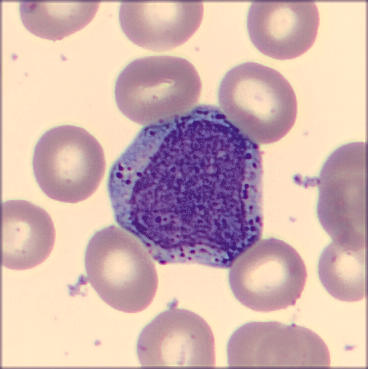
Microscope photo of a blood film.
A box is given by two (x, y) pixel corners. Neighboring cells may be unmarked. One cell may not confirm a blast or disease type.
(106, 105)-(265, 269): myelocyte